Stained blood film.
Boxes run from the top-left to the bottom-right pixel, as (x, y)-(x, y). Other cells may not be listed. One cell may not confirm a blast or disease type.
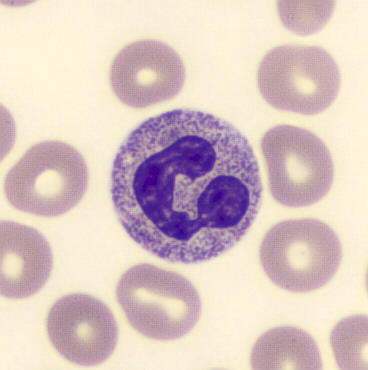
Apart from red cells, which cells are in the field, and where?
Neutrophil: (107, 106)-(265, 266)